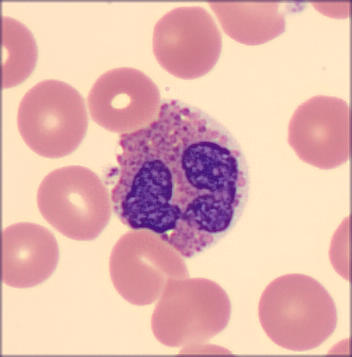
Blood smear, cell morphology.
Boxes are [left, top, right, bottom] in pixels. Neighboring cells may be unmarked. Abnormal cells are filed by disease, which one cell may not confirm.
Eosinophil: [111, 99, 250, 258]